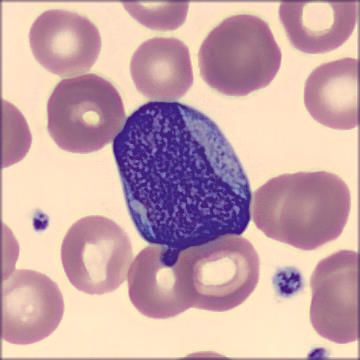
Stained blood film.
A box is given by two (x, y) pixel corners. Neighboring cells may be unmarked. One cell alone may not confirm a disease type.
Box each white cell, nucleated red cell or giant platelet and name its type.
Myeloblast: (111, 98)-(252, 250)